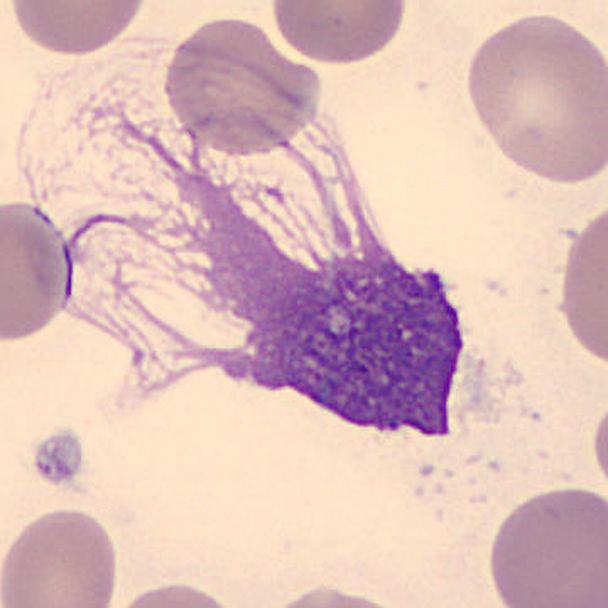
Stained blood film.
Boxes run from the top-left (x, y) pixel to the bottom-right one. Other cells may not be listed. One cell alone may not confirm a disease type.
(143, 141) to (475, 469): lysed cell